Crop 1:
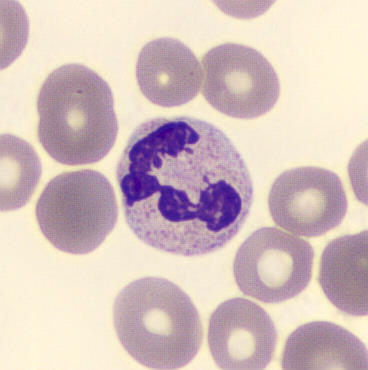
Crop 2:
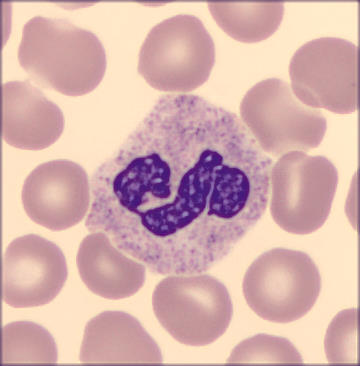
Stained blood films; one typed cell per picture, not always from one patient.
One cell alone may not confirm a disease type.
Crop 1: neutrophil
Crop 2: neutrophil